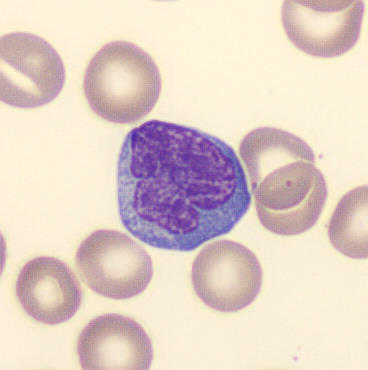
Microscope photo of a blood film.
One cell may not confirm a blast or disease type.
Hyperbasophilic/activated lymphocyte.